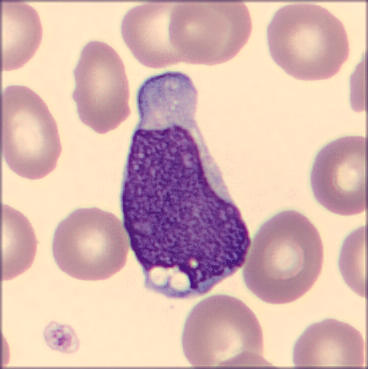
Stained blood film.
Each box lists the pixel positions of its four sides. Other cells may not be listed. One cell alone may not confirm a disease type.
Myeloblast: left=116, top=74, right=249, bottom=303